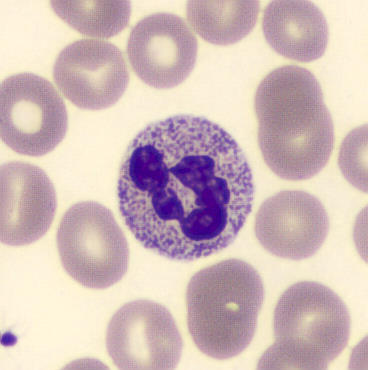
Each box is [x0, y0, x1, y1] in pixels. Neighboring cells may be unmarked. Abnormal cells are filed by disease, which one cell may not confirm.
Microscope photo of a blood film.
[114, 112, 258, 265]: neutrophil